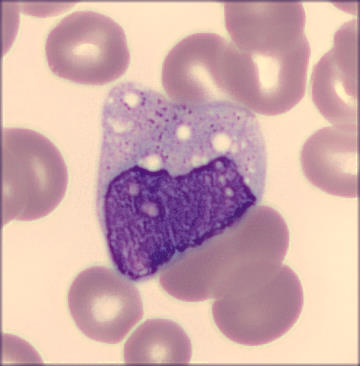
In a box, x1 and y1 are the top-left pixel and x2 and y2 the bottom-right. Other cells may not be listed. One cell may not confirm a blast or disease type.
Blood smear, cell morphology.
Monocyte: x1=95 y1=84 x2=267 y2=290